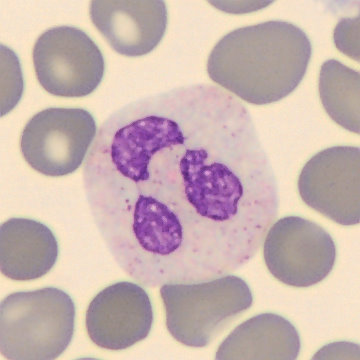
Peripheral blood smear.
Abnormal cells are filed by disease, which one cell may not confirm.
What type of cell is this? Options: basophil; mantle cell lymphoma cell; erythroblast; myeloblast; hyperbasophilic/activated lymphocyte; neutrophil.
Neutrophil.